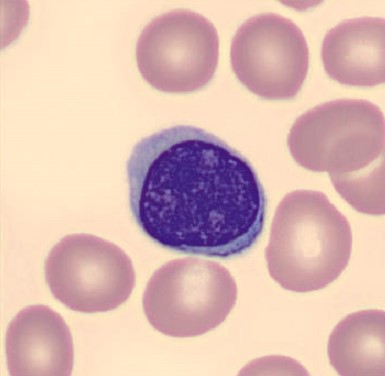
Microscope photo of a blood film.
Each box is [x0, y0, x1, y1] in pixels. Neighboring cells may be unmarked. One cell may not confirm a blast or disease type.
Lymphocyte: [121, 131, 263, 270]